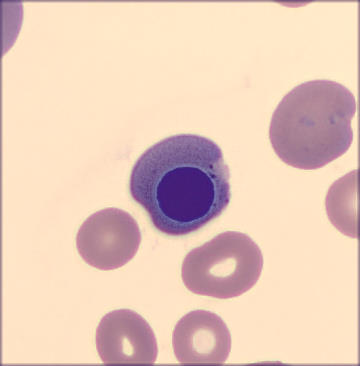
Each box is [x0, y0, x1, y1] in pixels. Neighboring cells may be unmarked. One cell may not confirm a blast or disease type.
Stained blood film.
Erythroblast: [129, 133, 231, 236]